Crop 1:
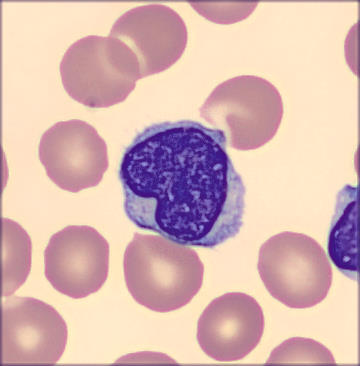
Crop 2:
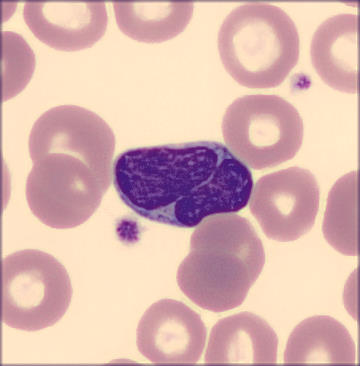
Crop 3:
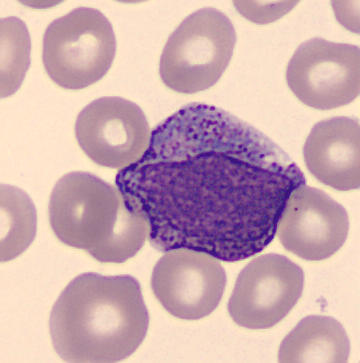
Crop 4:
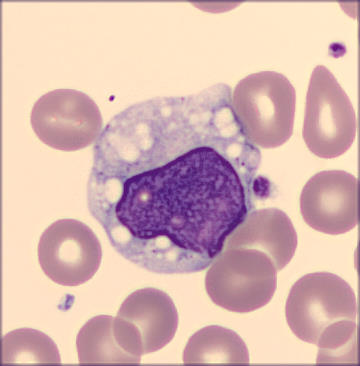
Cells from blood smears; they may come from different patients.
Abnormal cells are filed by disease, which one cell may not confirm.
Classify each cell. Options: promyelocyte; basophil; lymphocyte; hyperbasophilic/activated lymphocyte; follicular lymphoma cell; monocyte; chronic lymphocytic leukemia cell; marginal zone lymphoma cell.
Crop 1: follicular lymphoma cell
Crop 2: follicular lymphoma cell
Crop 3: promyelocyte
Crop 4: monocyte